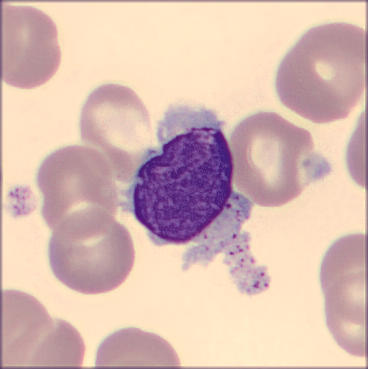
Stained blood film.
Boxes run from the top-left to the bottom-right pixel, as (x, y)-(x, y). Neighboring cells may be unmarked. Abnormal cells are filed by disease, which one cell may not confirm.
(129, 103)-(252, 267): large granular lymphocyte